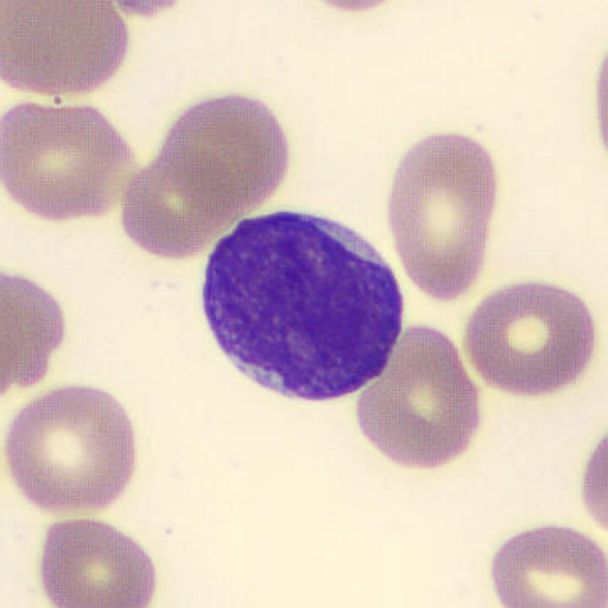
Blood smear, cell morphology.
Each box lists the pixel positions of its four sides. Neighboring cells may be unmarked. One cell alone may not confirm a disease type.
left=198, top=206, right=408, bottom=405: undifferentiated blast